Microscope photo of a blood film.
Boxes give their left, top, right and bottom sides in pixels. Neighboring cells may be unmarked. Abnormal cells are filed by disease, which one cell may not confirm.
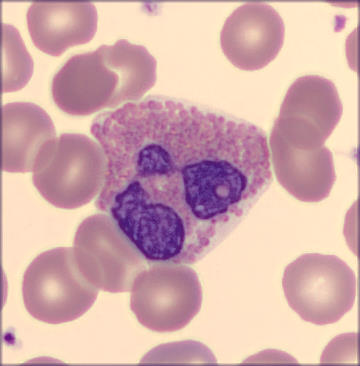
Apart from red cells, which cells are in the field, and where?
Eosinophil: left=90, top=92, right=272, bottom=267